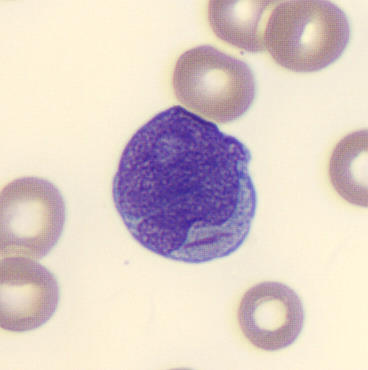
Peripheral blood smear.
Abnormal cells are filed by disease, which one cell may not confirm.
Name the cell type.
Myeloblast.